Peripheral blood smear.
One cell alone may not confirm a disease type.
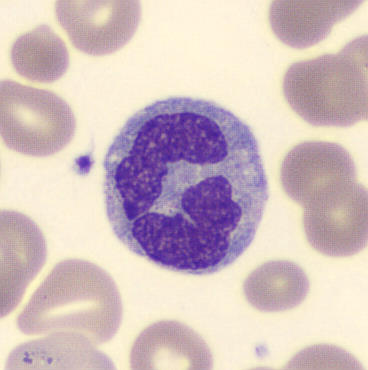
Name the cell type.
Monocyte.